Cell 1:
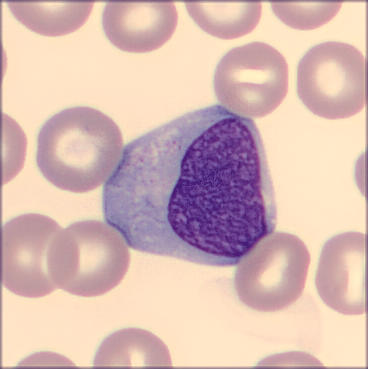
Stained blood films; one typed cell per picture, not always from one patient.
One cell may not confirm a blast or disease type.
Hyperbasophilic/activated lymphocyte.
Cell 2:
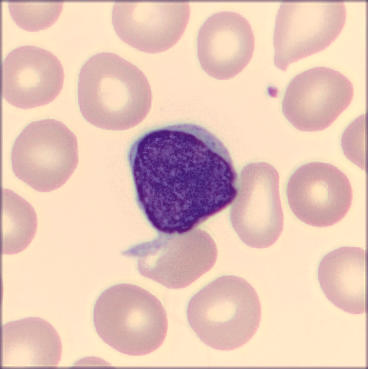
Sézary cell.
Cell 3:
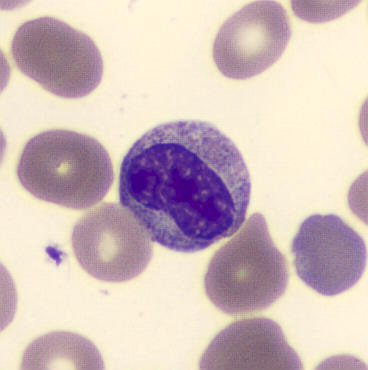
Metamyelocyte.
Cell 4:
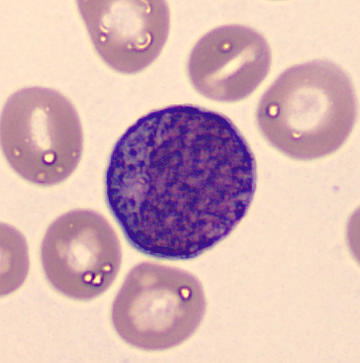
Promyelocyte.